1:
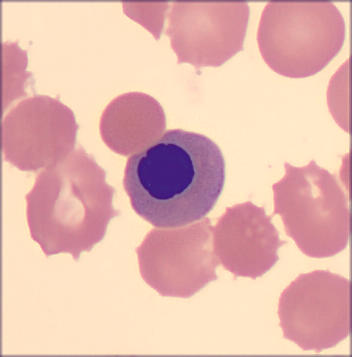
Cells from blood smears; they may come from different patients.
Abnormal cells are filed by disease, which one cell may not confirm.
Erythroblast.
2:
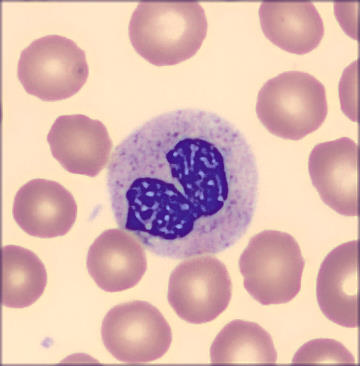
Neutrophil.
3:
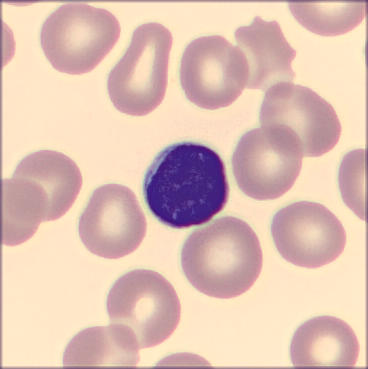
Chronic lymphocytic leukemia cell.
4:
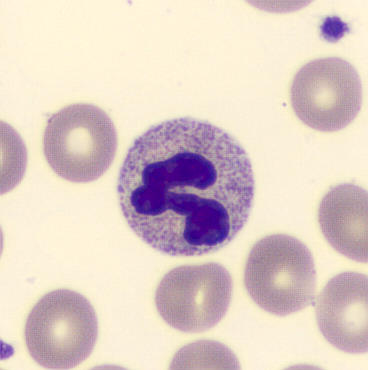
Neutrophil.